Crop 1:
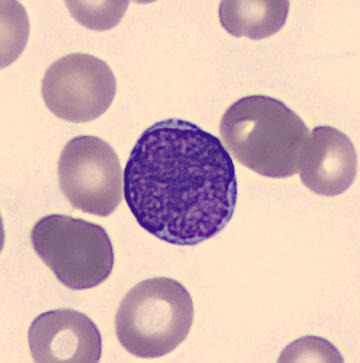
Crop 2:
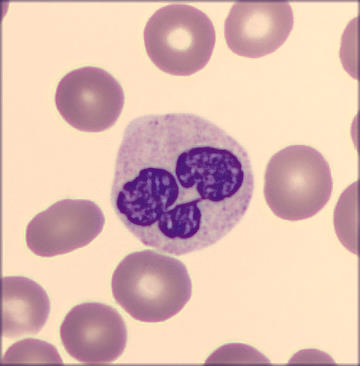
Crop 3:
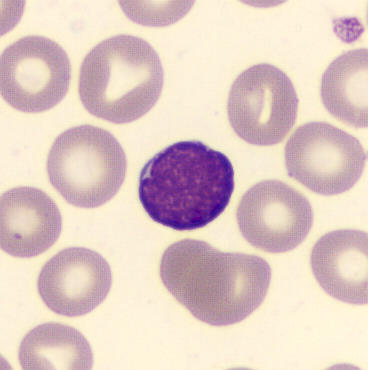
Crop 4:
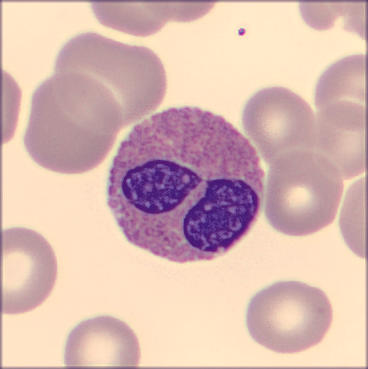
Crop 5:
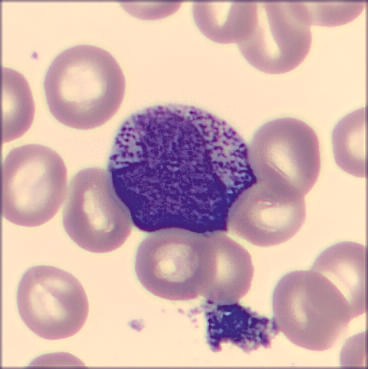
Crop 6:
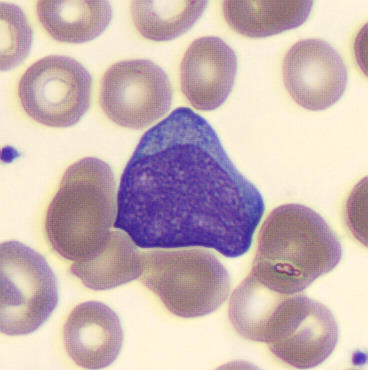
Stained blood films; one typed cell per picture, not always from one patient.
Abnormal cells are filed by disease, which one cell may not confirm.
Crop 1: lymphoblast
Crop 2: neutrophil
Crop 3: lymphocyte
Crop 4: eosinophil
Crop 5: myelocyte
Crop 6: undifferentiated blast